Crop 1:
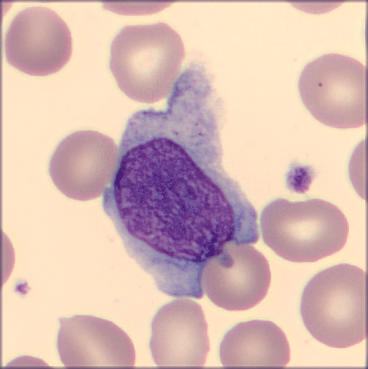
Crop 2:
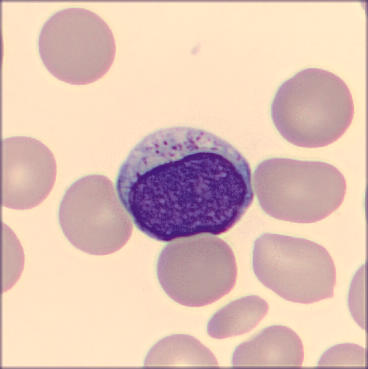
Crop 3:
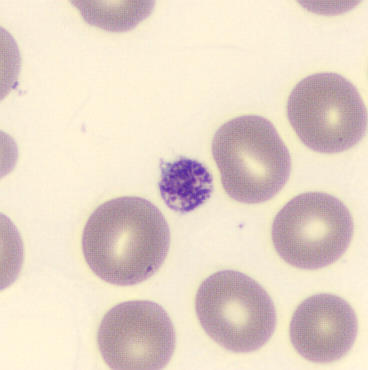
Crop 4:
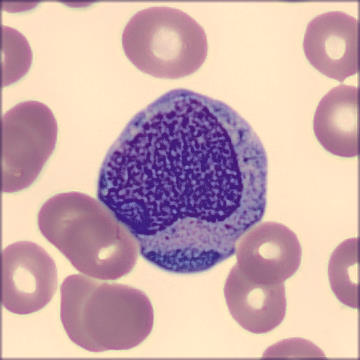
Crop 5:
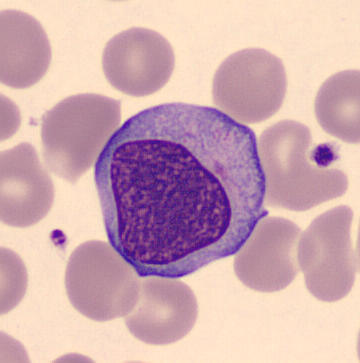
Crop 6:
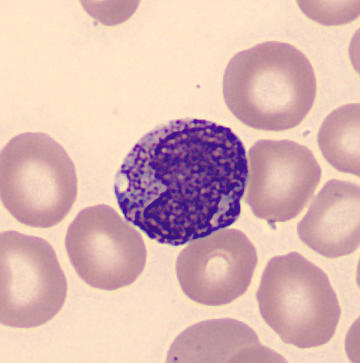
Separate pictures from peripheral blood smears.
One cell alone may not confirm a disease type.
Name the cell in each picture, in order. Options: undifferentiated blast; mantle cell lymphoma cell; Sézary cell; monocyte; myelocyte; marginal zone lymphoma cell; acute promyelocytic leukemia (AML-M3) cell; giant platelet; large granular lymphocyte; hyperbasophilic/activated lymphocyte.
Crop 1: hyperbasophilic/activated lymphocyte
Crop 2: large granular lymphocyte
Crop 3: giant platelet
Crop 4: acute promyelocytic leukemia (AML-M3) cell
Crop 5: hyperbasophilic/activated lymphocyte
Crop 6: myelocyte